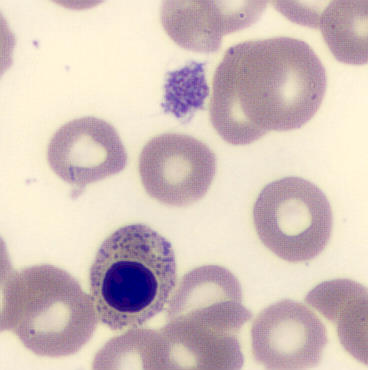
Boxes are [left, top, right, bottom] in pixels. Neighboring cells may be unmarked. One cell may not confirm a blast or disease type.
Microscope photo of a blood film.
[88, 220, 177, 330]: erythroblast